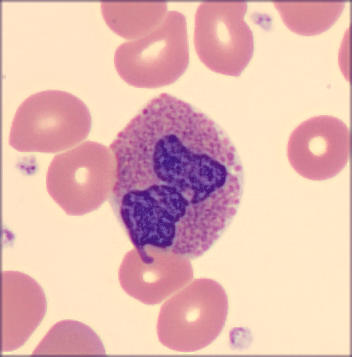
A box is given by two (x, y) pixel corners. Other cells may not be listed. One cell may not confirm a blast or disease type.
Microscope photo of a blood film.
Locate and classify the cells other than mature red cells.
Eosinophil: (106, 93)-(245, 262)